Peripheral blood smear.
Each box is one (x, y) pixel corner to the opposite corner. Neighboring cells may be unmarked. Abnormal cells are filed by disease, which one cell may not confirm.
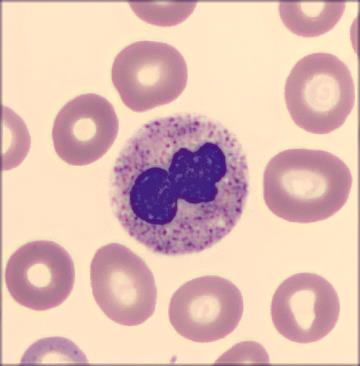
(107, 113) to (250, 258): neutrophil